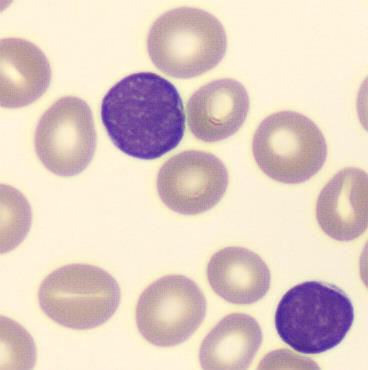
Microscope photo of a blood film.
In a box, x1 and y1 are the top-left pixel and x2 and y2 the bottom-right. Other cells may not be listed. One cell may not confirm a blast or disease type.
Follicular lymphoma cell: x1=97 y1=68 x2=186 y2=161
Follicular lymphoma cell: x1=272 y1=278 x2=356 y2=354